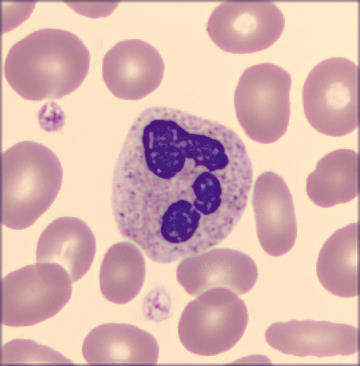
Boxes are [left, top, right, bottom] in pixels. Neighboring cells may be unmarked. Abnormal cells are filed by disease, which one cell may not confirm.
Blood smear, cell morphology.
Neutrophil: [110, 105, 252, 263]